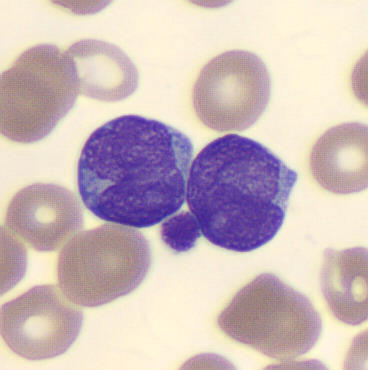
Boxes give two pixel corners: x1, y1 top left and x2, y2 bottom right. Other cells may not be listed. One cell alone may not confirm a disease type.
Blood smear, cell morphology.
x1=73 y1=110 x2=193 y2=230: undifferentiated blast
x1=185 y1=130 x2=299 y2=255: undifferentiated blast